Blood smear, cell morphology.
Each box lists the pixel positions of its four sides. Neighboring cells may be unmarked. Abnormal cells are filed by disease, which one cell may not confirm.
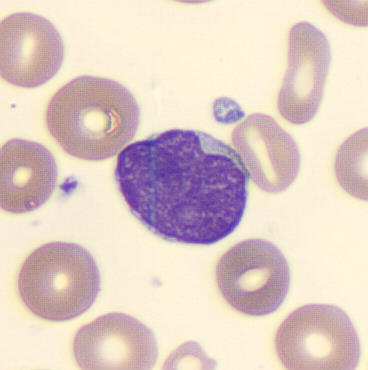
left=112, top=125, right=250, bottom=249: mantle cell lymphoma cell